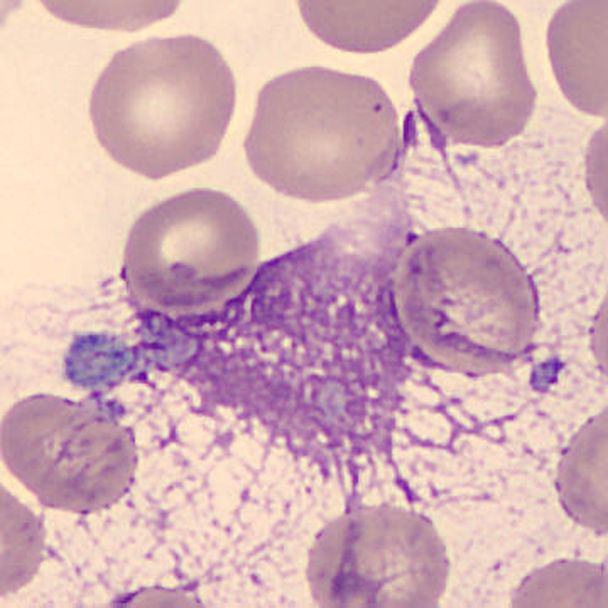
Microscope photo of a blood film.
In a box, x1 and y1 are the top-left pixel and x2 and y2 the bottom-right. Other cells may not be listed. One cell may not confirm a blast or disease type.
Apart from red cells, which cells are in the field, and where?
Lysed cell: x1=18 y1=223 x2=602 y2=596